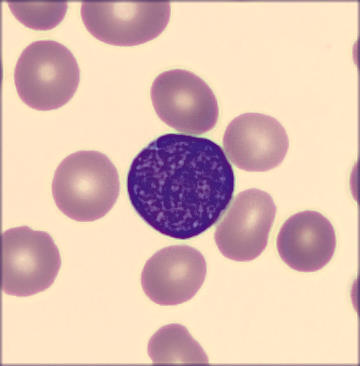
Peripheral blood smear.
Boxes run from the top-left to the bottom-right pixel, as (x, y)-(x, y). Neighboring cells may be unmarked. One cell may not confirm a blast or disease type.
(124, 132)-(236, 240): follicular lymphoma cell